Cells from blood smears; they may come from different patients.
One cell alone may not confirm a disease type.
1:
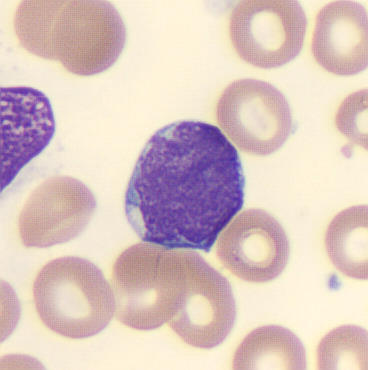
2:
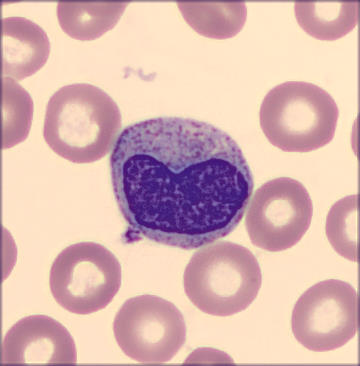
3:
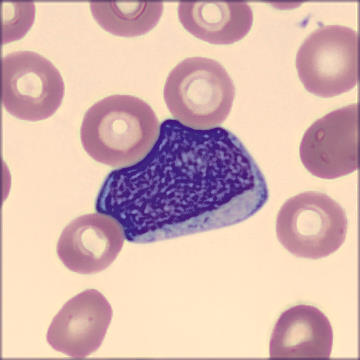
1: lymphoblast
2: metamyelocyte
3: undifferentiated blast